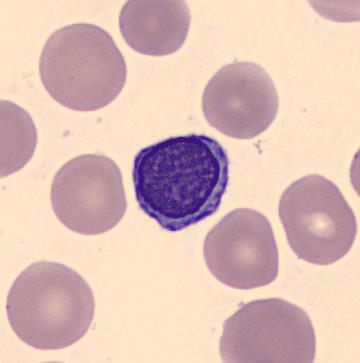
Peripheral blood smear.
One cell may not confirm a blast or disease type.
Chronic lymphocytic leukemia cell.